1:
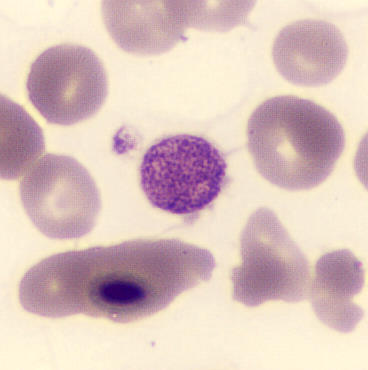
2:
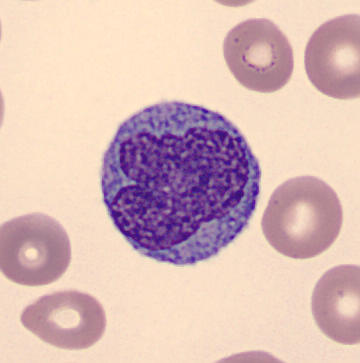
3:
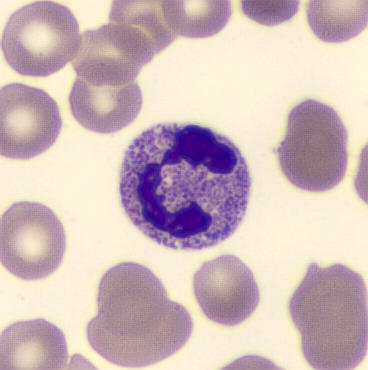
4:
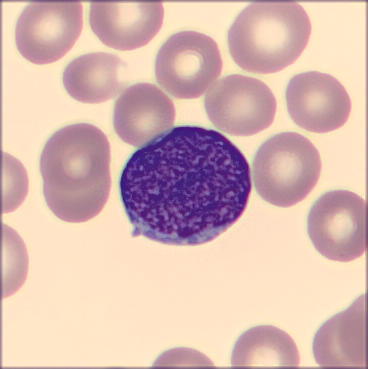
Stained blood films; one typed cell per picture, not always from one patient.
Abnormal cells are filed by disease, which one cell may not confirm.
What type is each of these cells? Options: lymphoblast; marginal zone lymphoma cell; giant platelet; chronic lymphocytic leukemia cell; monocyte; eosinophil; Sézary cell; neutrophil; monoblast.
1: giant platelet
2: monoblast
3: neutrophil
4: lymphoblast